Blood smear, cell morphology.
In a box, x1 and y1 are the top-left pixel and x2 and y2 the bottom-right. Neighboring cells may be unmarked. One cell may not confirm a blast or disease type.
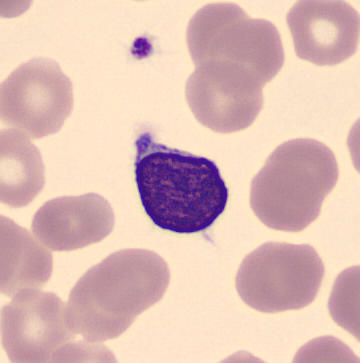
Marginal zone lymphoma cell: x1=131 y1=134 x2=228 y2=236